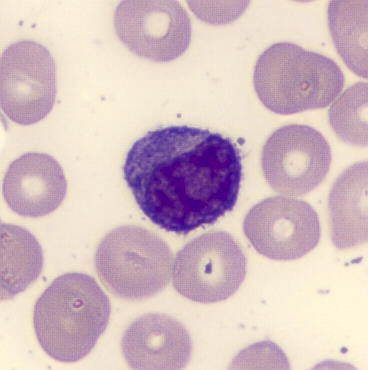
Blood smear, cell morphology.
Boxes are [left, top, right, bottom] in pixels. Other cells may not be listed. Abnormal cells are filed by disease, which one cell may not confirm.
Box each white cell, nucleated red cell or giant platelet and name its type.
Lymphoblast: [121, 121, 245, 235]